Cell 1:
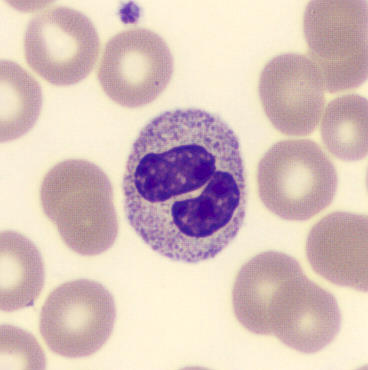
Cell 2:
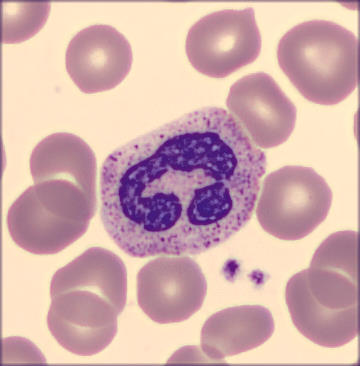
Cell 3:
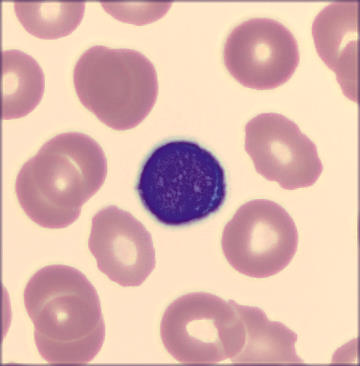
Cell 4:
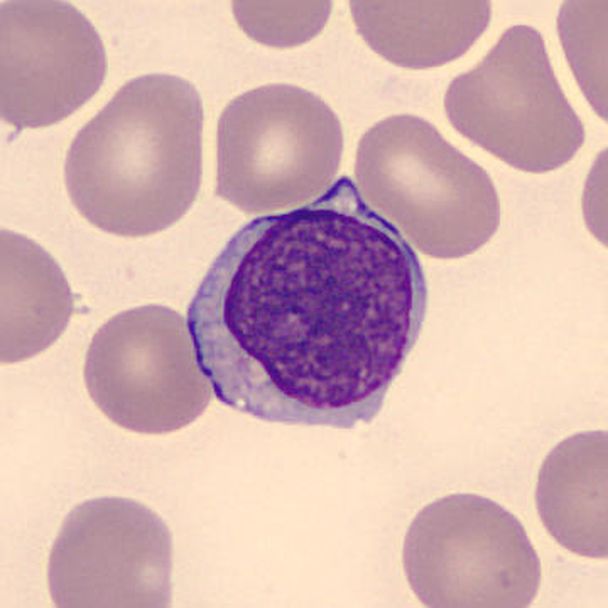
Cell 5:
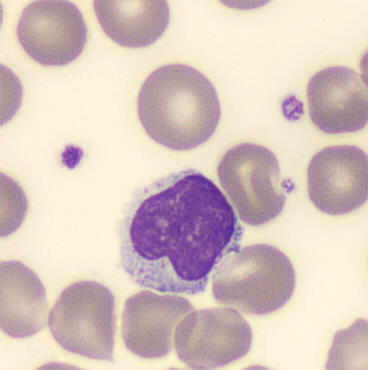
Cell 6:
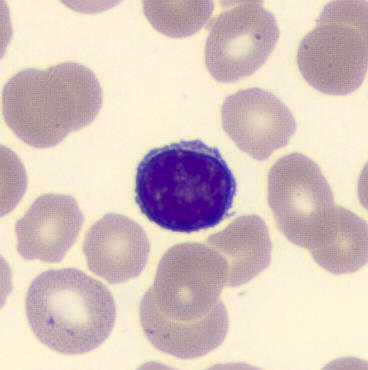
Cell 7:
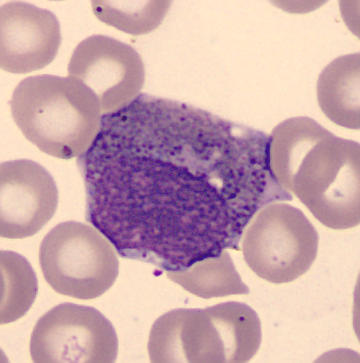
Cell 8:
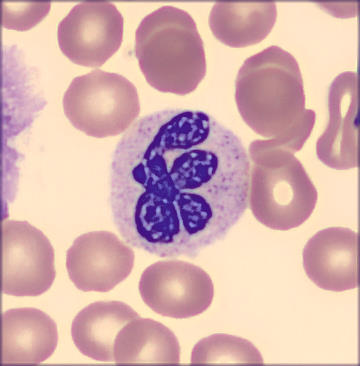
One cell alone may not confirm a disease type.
Separate pictures from peripheral blood smears.
Cell 1: neutrophil
Cell 2: neutrophil
Cell 3: lymphocyte
Cell 4: marginal zone lymphoma cell
Cell 5: large granular lymphocyte
Cell 6: chronic lymphocytic leukemia cell
Cell 7: promyelocyte
Cell 8: neutrophil